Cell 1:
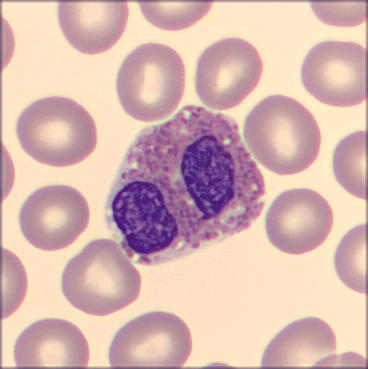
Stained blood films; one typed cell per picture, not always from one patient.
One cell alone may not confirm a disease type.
Eosinophil.
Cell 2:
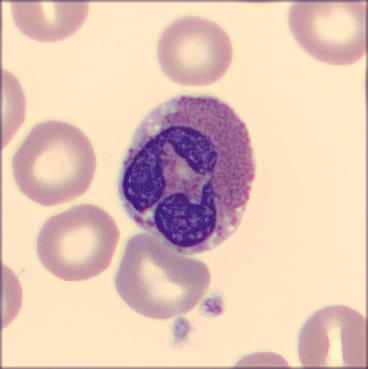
Eosinophil.
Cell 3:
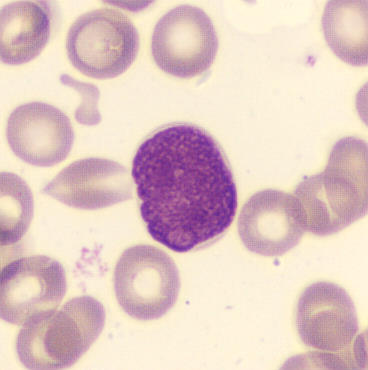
Lymphoblast.
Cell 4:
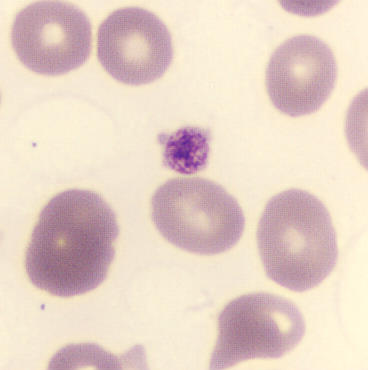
Giant platelet.